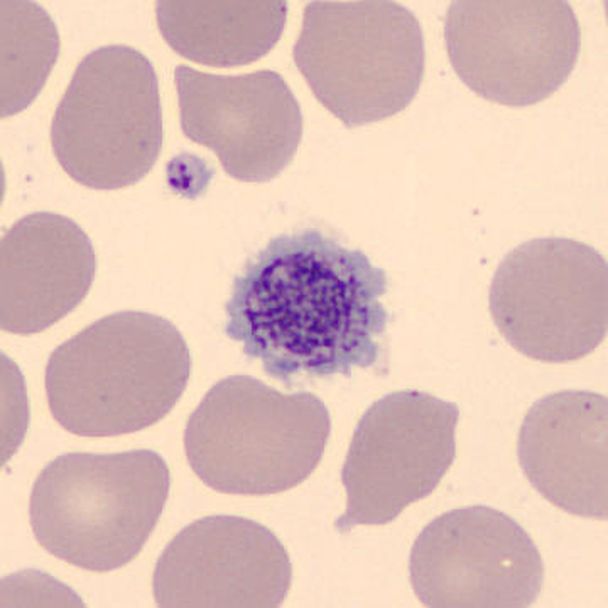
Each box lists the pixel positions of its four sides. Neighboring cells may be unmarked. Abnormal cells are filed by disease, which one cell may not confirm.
Peripheral blood smear.
Giant platelet: left=225, top=226, right=390, bottom=387